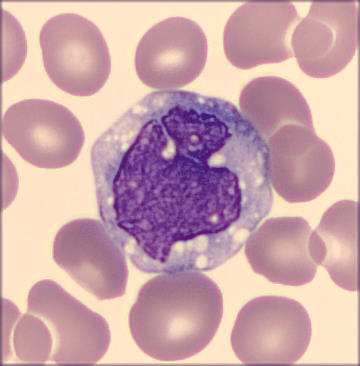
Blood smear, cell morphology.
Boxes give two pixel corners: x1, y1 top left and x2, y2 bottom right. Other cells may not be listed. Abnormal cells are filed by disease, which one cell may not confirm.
Monocyte: x1=90 y1=87 x2=273 y2=277